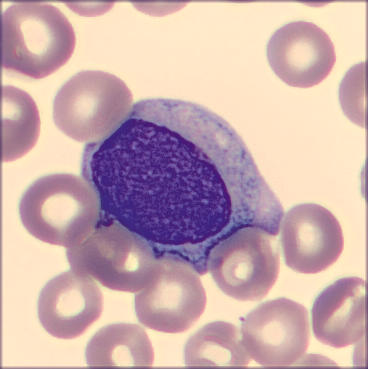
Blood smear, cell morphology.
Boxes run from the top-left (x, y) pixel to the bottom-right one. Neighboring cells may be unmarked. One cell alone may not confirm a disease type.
Myeloblast: (79, 97) to (281, 277)